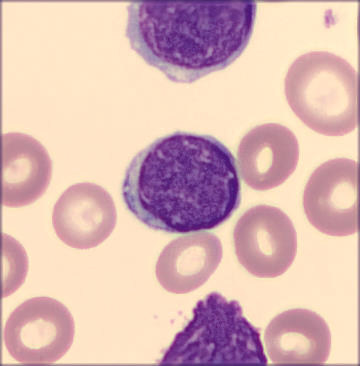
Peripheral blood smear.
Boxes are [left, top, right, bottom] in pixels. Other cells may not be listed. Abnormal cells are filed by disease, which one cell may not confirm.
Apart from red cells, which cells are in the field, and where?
3 cells are marked: chronic lymphocytic leukemia cell (2) and lysed cell (1).
Chronic lymphocytic leukemia cell: [113, 0, 248, 90]
Chronic lymphocytic leukemia cell: [121, 130, 240, 235]
Lysed cell: [165, 289, 264, 355]